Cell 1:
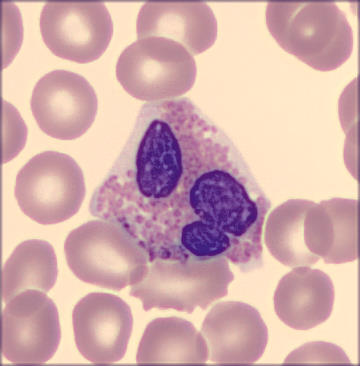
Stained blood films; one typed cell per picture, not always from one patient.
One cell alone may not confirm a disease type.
Eosinophil.
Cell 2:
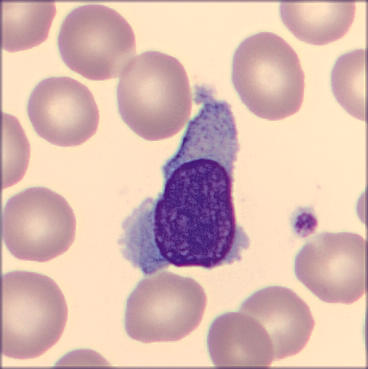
Hyperbasophilic/activated lymphocyte.
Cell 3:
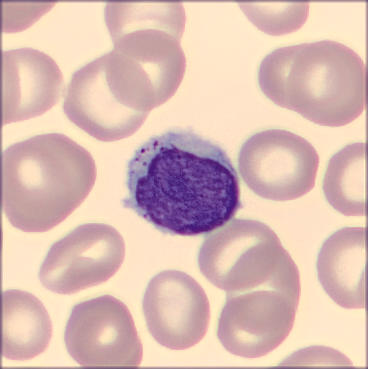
Large granular lymphocyte.